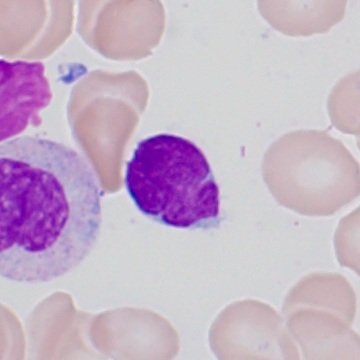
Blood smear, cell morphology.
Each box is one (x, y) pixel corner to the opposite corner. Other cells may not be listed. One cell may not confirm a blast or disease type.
Neutrophil: (0, 130) to (92, 267)
Follicular lymphoma cell: (122, 129) to (225, 236)